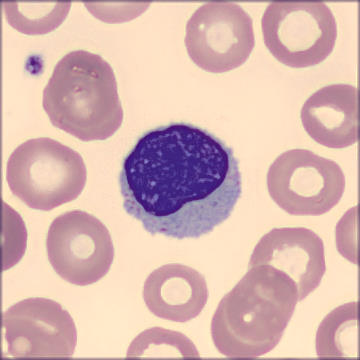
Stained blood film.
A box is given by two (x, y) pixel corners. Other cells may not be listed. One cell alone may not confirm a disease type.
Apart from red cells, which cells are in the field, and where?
Large granular lymphocyte: (118, 120)-(243, 242)